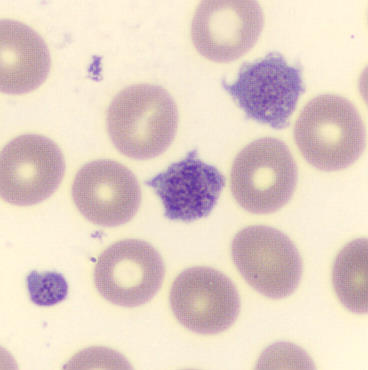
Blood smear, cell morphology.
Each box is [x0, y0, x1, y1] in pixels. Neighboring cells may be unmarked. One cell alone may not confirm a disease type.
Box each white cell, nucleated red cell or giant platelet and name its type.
Giant platelet: [145, 154, 225, 222]
Giant platelet: [224, 51, 303, 129]